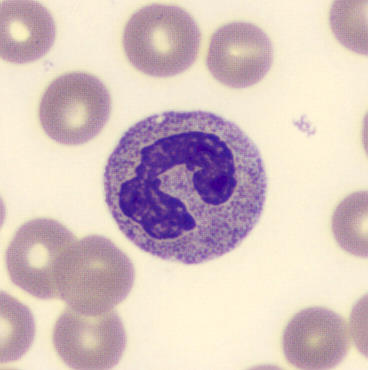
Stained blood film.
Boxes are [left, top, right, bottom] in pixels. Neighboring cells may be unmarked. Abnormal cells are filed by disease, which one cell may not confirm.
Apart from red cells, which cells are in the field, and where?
Neutrophil: [100, 106, 270, 267]